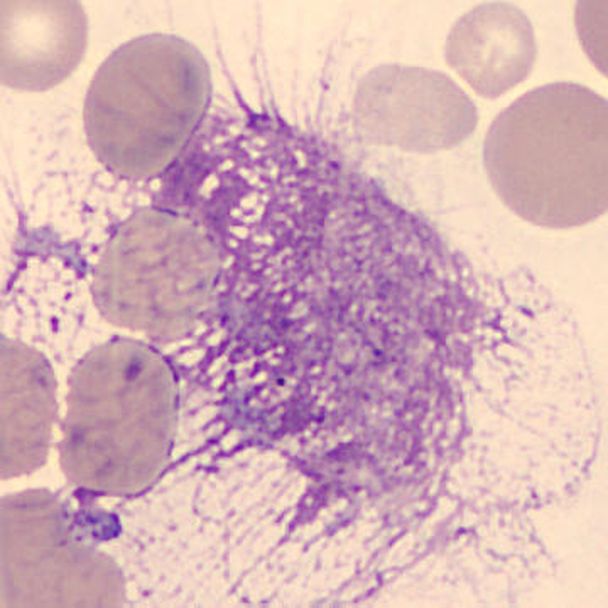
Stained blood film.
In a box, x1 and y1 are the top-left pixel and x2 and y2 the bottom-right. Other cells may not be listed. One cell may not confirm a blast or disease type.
x1=141 y1=94 x2=528 y2=588: lysed cell